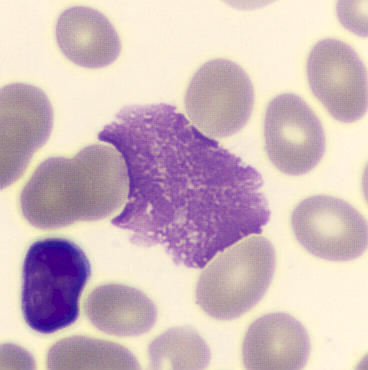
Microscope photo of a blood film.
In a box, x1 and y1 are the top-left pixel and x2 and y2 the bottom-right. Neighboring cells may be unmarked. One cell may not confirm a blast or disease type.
x1=98 y1=102 x2=271 y2=270: lysed cell